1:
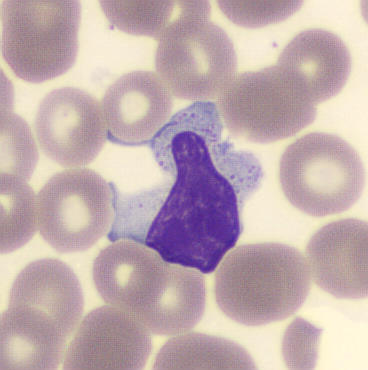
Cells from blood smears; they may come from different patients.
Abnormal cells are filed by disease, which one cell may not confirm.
Large granular lymphocyte.
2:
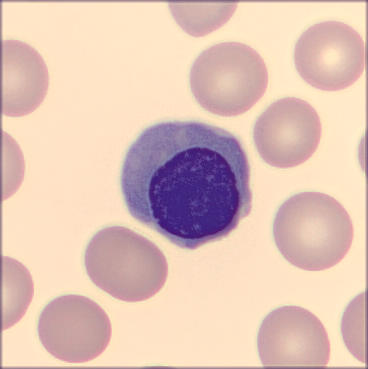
Erythroblast.
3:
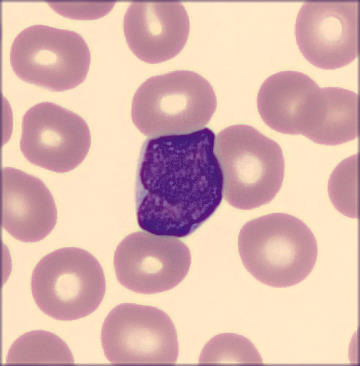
Follicular lymphoma cell.